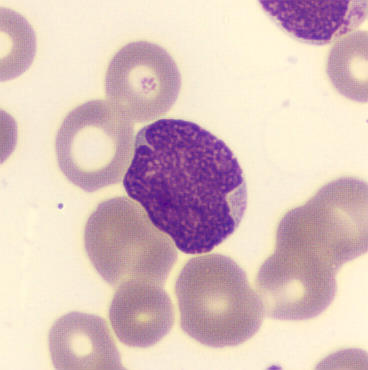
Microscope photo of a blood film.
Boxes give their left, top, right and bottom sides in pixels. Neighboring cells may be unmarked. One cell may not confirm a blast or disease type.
Myeloblast: left=123, top=115, right=250, bottom=255